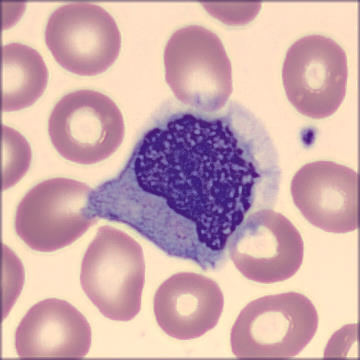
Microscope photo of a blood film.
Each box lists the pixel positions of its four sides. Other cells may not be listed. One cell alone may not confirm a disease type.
left=90, top=100, right=278, bottom=271: monocyte